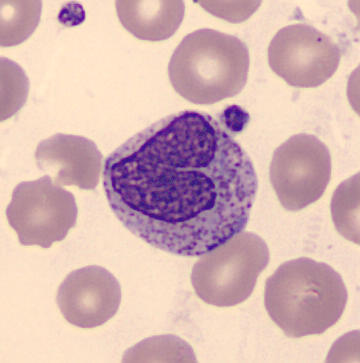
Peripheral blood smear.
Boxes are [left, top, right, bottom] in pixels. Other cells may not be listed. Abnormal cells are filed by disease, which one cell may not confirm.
[101, 109, 256, 258]: metamyelocyte